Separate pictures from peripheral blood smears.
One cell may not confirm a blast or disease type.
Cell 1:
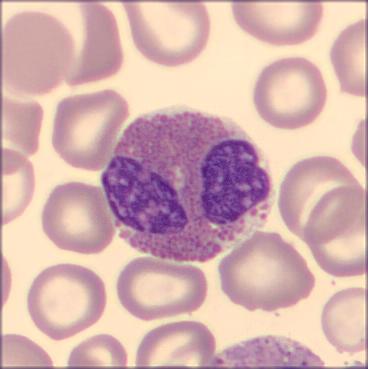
Eosinophil.
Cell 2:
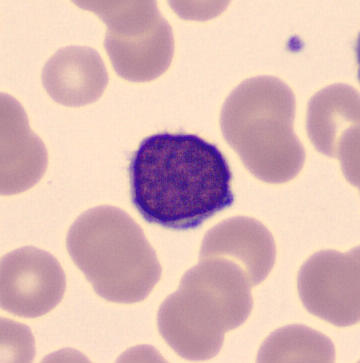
Marginal zone lymphoma cell.